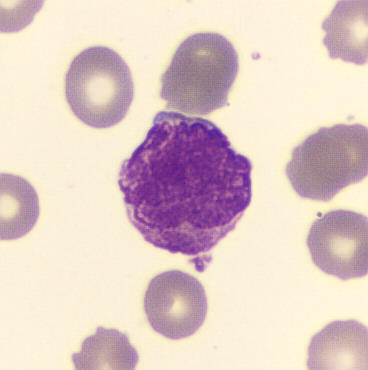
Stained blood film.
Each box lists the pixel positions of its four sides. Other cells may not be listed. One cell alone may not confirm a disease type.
left=115, top=106, right=255, bottom=256: acute promyelocytic leukemia (AML-M3) cell